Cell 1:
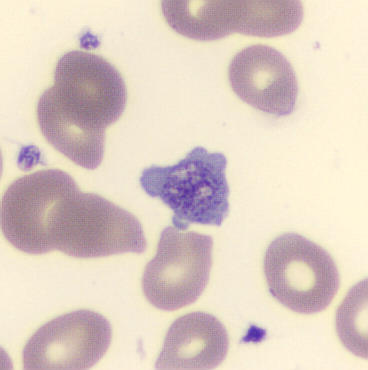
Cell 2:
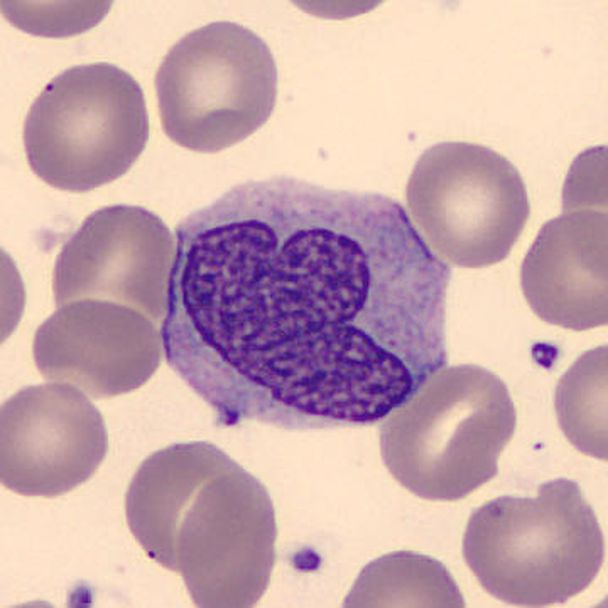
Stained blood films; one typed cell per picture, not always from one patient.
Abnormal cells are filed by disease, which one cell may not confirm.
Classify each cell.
Cell 1: giant platelet
Cell 2: monocyte